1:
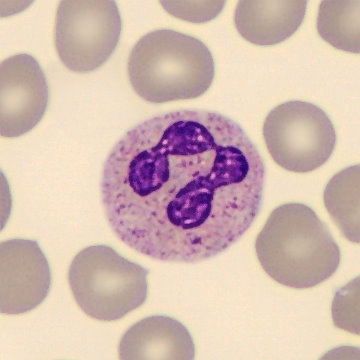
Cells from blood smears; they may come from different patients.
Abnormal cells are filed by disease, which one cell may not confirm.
Neutrophil.
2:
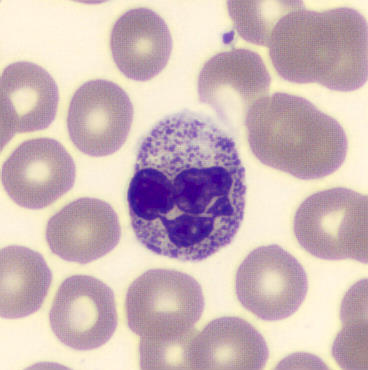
Neutrophil.
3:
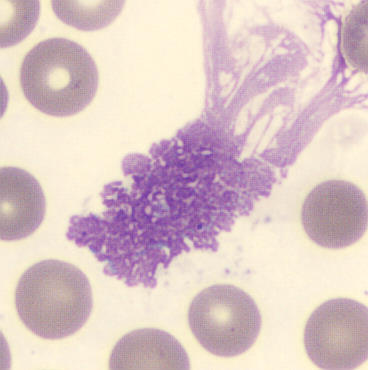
Lysed cell.
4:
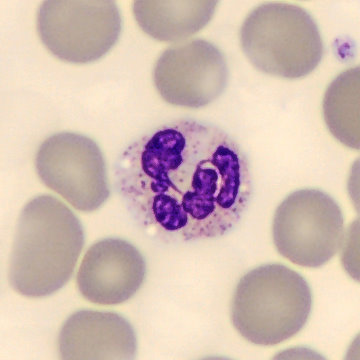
Neutrophil.
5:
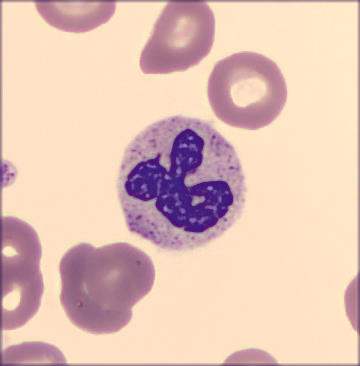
Neutrophil.
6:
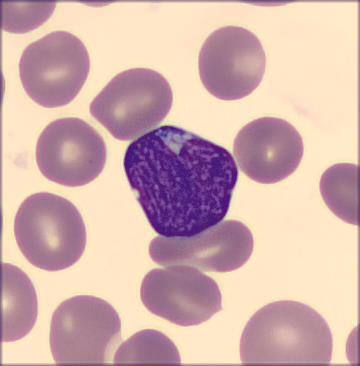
Follicular lymphoma cell.